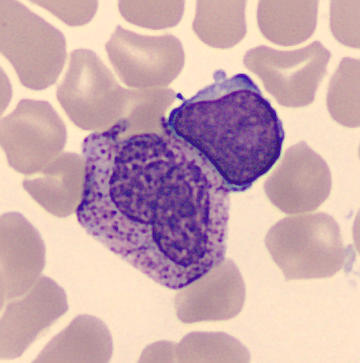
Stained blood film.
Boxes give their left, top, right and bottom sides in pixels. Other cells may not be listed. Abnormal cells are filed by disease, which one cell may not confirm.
left=78, top=103, right=229, bottom=290: metamyelocyte